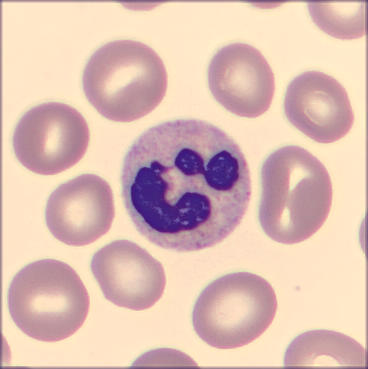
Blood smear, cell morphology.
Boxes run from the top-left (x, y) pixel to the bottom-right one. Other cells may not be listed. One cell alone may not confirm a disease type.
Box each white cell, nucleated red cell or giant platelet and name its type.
Neutrophil: (120, 117) to (254, 254)